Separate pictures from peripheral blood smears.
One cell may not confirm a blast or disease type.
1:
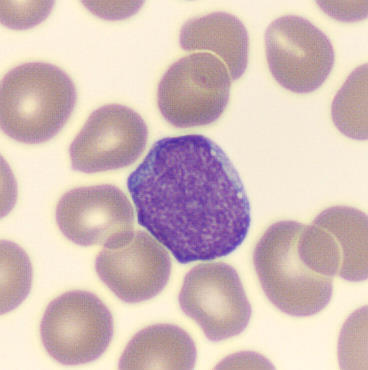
Undifferentiated blast.
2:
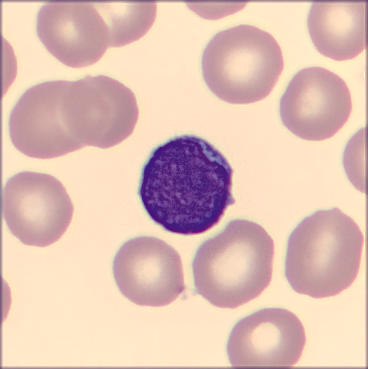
Chronic lymphocytic leukemia cell.
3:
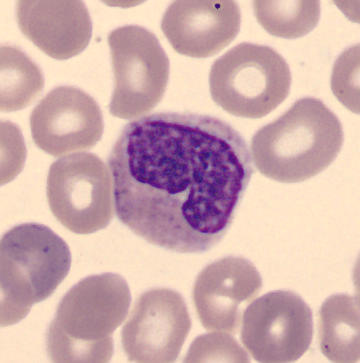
Metamyelocyte.